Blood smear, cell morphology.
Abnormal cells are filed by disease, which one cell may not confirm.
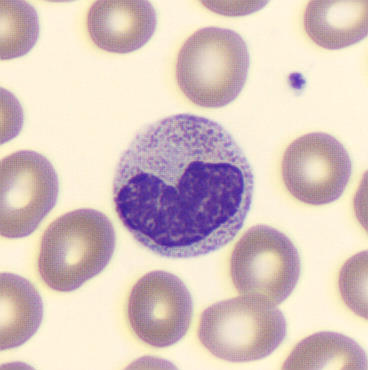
Cell type: metamyelocyte.